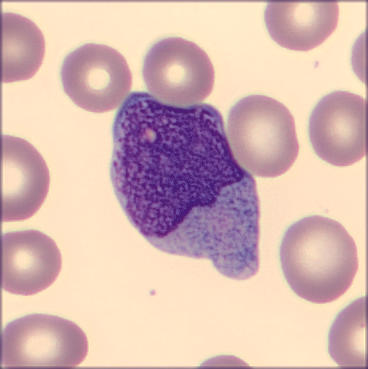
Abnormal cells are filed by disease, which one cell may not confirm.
Blood smear, cell morphology.
Cell type: monoblast.